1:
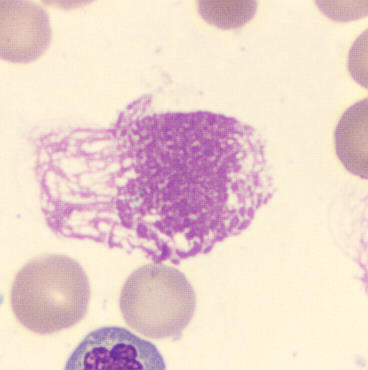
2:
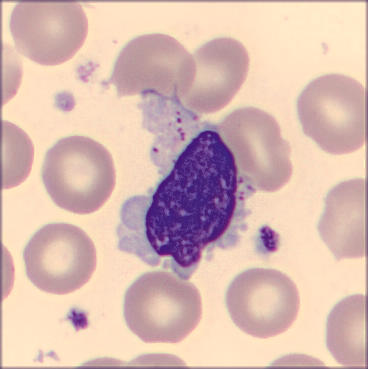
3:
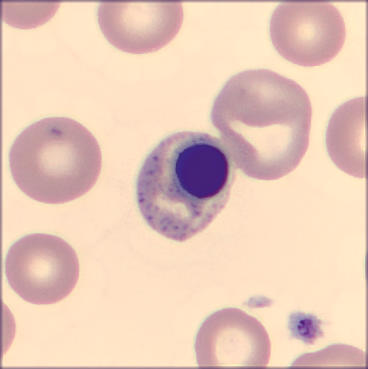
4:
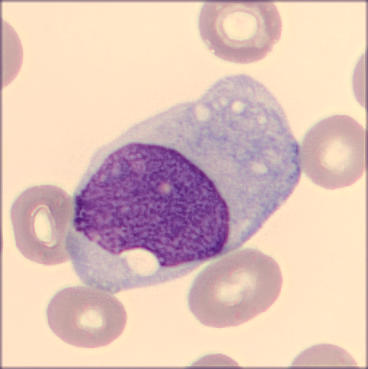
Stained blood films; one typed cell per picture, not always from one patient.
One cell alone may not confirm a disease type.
1: lysed cell
2: large granular lymphocyte
3: erythroblast
4: monoblast